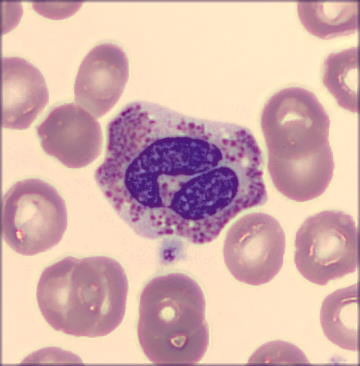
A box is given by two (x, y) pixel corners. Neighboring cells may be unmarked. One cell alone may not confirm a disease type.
Stained blood film.
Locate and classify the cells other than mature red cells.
Eosinophil: (93, 99)-(265, 245)